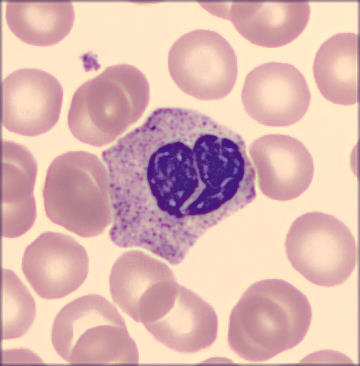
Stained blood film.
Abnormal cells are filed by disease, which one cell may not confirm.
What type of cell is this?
Neutrophil.